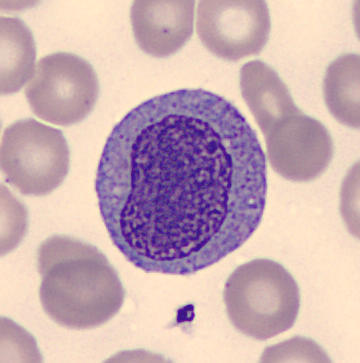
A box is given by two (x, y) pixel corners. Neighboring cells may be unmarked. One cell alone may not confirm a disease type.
Blood smear, cell morphology.
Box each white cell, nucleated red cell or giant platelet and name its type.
Monoblast: (94, 88)-(266, 277)